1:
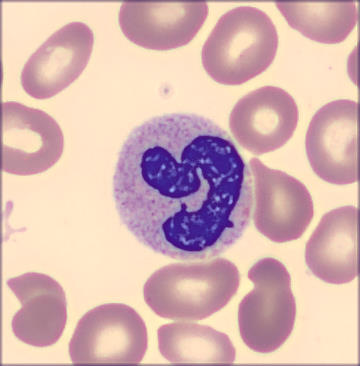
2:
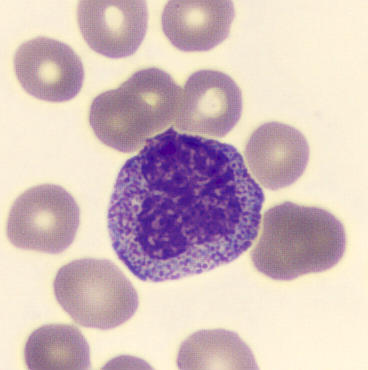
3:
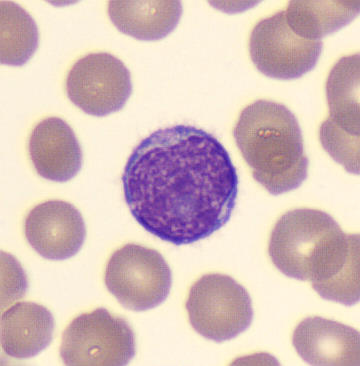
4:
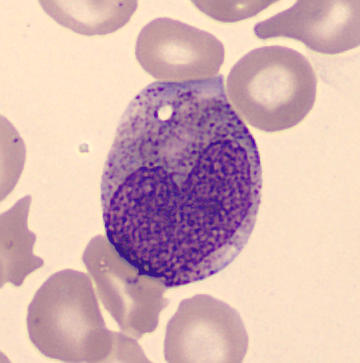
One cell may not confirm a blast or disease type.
Separate pictures from peripheral blood smears.
1: neutrophil
2: myelocyte
3: mantle cell lymphoma cell
4: promyelocyte